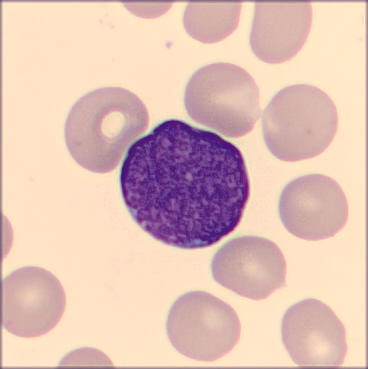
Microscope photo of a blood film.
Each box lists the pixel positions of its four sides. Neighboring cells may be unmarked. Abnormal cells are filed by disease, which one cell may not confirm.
Lymphoblast: left=118, top=117, right=252, bottom=250